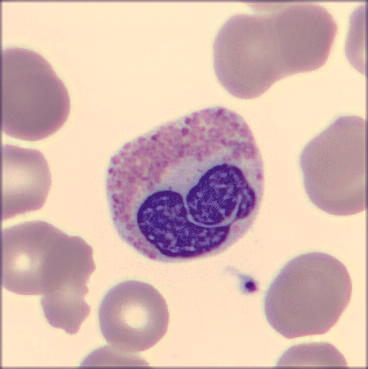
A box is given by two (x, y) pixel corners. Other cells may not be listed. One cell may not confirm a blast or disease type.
Blood smear, cell morphology.
Eosinophil: (104, 105)-(265, 261)